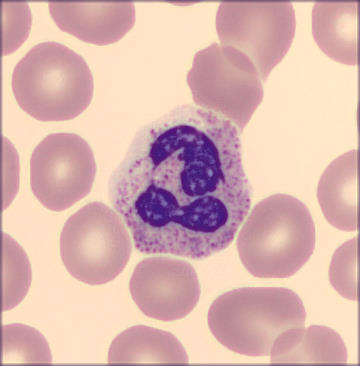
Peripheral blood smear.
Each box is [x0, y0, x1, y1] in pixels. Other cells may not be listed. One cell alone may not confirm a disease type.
[109, 102, 252, 259]: neutrophil